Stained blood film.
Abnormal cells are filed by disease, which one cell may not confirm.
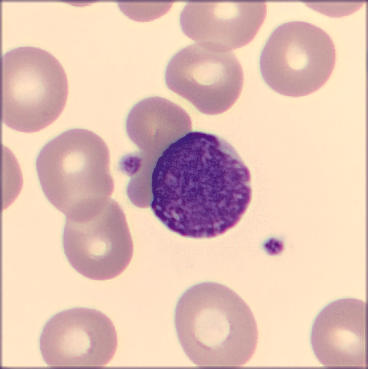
Lymphoblast.